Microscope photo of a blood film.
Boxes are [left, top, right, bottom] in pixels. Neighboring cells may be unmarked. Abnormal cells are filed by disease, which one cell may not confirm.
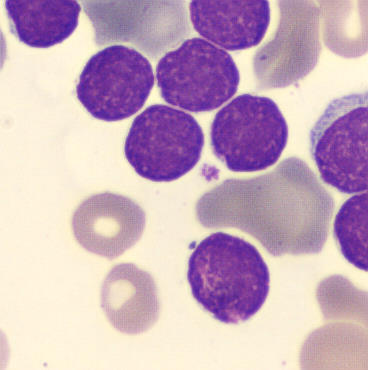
Follicular lymphoma cell: [75, 44, 153, 120]
Follicular lymphoma cell: [115, 125, 212, 192]
Follicular lymphoma cell: [148, 43, 233, 106]
Follicular lymphoma cell: [185, 230, 271, 326]
Follicular lymphoma cell: [208, 92, 290, 174]
5 cells are marked: follicular lymphoma cell (5).